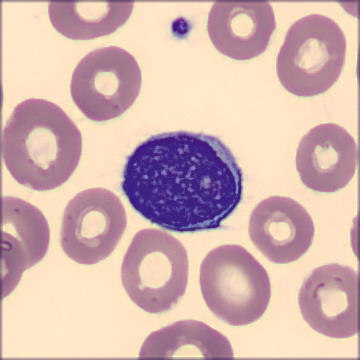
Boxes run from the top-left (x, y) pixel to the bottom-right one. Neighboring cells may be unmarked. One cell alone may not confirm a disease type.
Stained blood film.
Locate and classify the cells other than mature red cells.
Lymphocyte: (121, 134) to (244, 240)